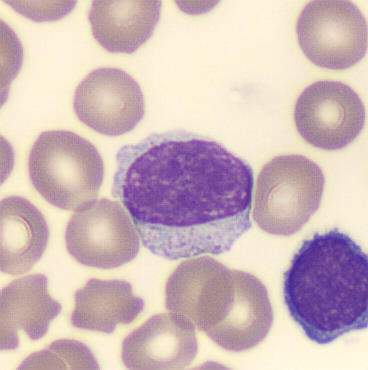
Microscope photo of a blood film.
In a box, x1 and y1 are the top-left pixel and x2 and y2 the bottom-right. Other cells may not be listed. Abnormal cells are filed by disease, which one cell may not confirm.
Large granular lymphocyte: x1=110 y1=124 x2=258 y2=262
Large granular lymphocyte: x1=279 y1=228 x2=368 y2=343